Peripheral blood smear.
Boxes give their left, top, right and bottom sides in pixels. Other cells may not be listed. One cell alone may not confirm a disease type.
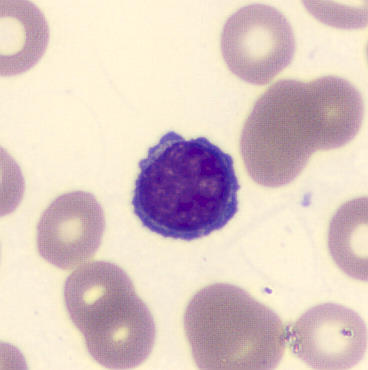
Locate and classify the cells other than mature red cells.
Lymphocyte: left=130, top=129, right=241, bottom=242